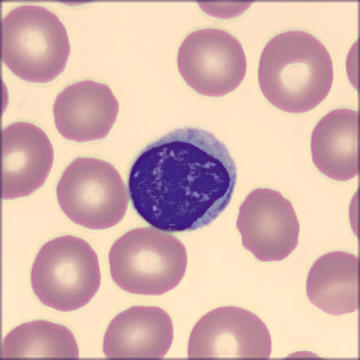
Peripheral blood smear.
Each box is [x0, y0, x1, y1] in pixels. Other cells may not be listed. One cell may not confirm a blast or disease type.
[127, 124, 238, 233]: chronic lymphocytic leukemia cell